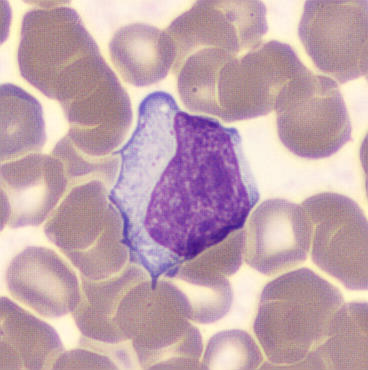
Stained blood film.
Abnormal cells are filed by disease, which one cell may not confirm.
This is a hyperbasophilic/activated lymphocyte.